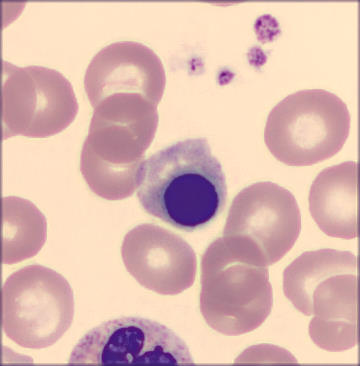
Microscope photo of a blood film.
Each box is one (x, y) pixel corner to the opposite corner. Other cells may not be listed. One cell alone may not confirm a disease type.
(136, 137) to (228, 227): erythroblast